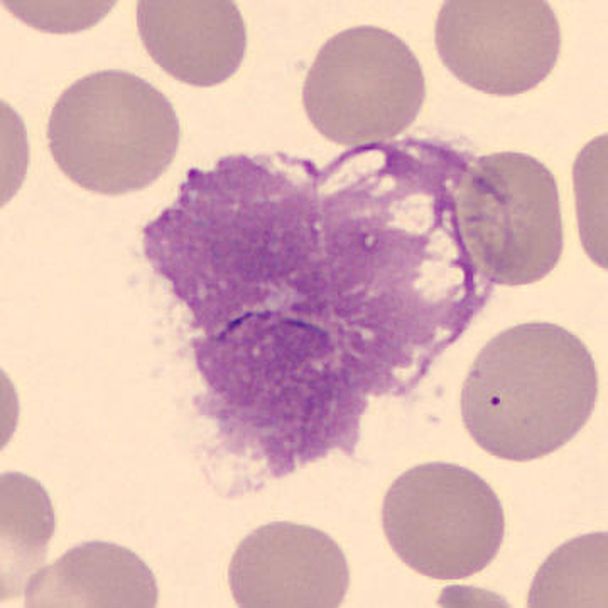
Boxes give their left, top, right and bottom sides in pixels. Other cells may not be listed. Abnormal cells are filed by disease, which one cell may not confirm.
Blood smear, cell morphology.
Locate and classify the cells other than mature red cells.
Lysed cell: left=143, top=135, right=498, bottom=498